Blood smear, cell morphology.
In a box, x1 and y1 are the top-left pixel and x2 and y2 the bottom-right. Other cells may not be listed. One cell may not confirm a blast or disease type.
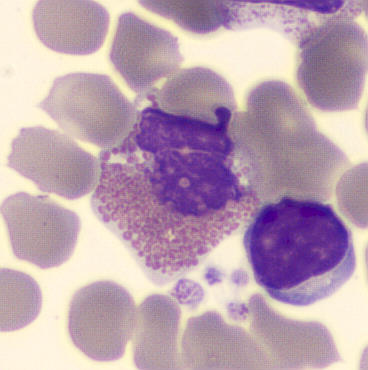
Eosinophil: x1=90 y1=98 x2=256 y2=284
Lymphocyte: x1=248 y1=186 x2=340 y2=297